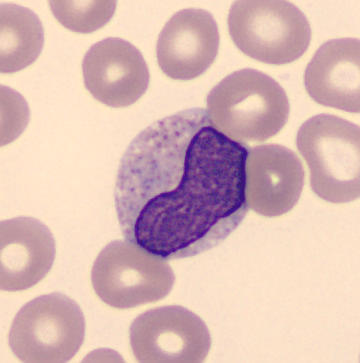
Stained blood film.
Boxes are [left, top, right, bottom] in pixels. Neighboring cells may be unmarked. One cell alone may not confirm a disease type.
Metamyelocyte: [112, 107, 252, 262]